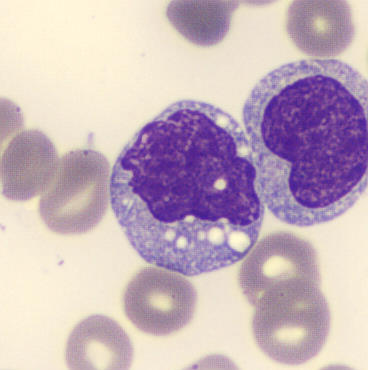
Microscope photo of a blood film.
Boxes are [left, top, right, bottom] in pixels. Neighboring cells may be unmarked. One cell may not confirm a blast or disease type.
Monocyte: [106, 98, 266, 278]
Lymphocyte: [241, 51, 352, 244]